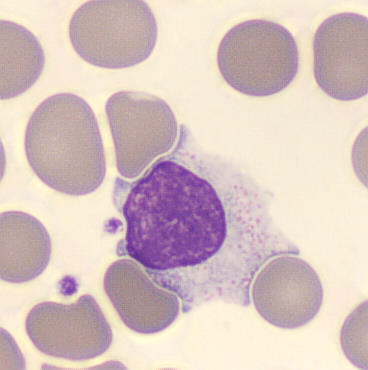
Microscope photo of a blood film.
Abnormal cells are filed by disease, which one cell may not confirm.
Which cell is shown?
Large granular lymphocyte.